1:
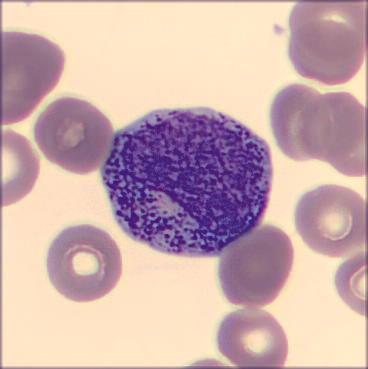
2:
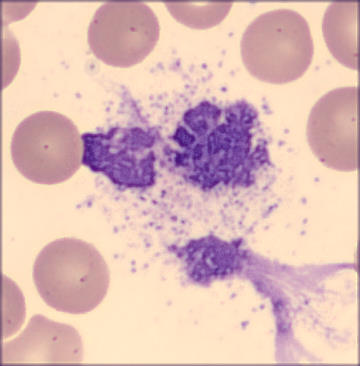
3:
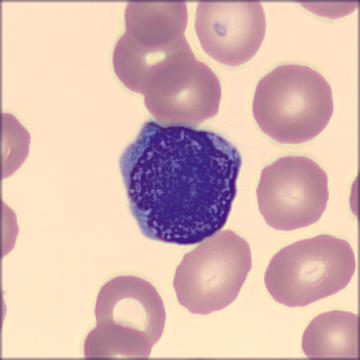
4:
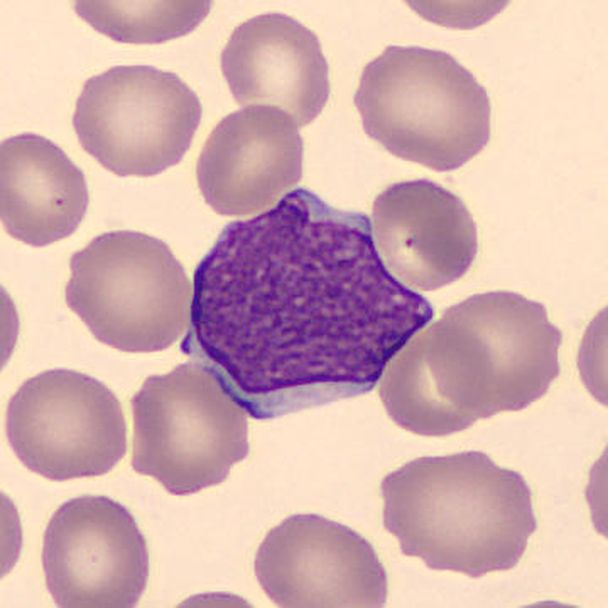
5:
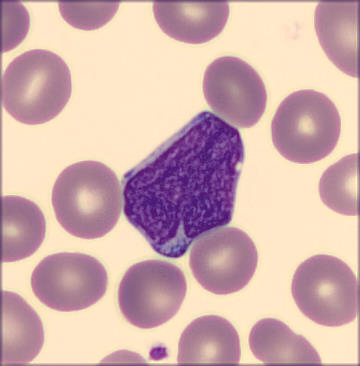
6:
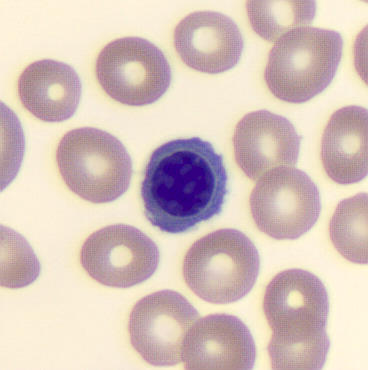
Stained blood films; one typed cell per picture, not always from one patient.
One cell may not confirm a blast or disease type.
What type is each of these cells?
1: promyelocyte
2: lysed cell
3: lymphoblast
4: myeloblast
5: follicular lymphoma cell
6: erythroblast